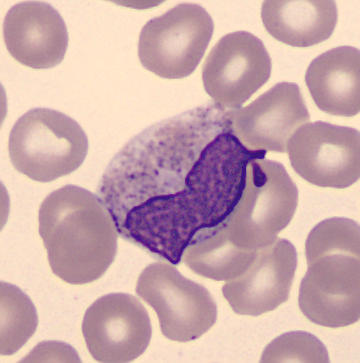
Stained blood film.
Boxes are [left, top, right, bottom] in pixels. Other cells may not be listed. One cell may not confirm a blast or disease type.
Metamyelocyte: [96, 104, 250, 266]